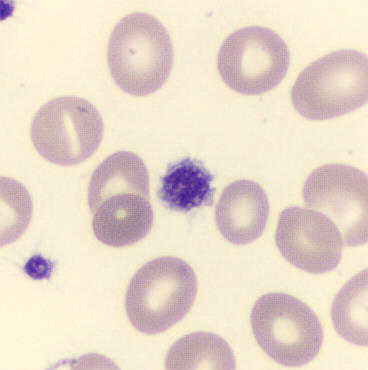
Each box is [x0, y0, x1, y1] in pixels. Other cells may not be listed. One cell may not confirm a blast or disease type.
Stained blood film.
Giant platelet: [155, 158, 218, 212]